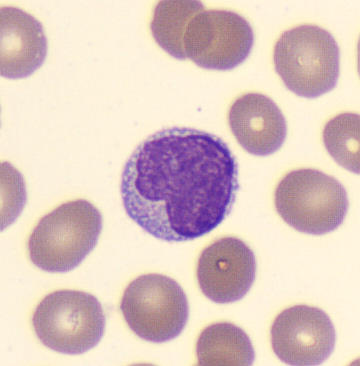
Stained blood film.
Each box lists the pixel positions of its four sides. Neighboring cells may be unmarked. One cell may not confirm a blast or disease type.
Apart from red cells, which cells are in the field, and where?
Monocyte: left=116, top=123, right=241, bottom=246